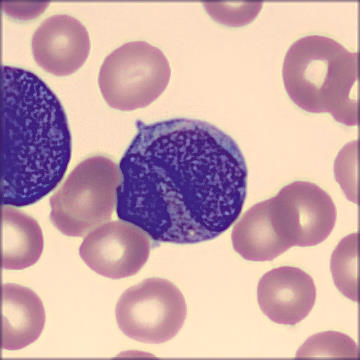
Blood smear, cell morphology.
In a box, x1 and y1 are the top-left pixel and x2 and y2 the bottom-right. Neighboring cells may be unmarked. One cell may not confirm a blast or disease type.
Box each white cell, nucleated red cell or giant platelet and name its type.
Acute promyelocytic leukemia (AML-M3) cell: x1=2 y1=34 x2=73 y2=205
Acute promyelocytic leukemia (AML-M3) cell: x1=114 y1=115 x2=250 y2=248